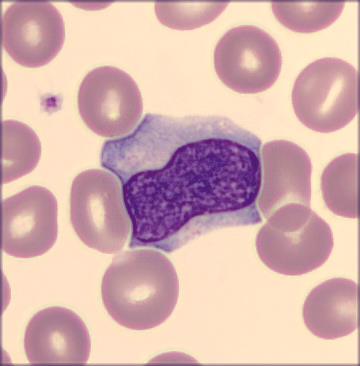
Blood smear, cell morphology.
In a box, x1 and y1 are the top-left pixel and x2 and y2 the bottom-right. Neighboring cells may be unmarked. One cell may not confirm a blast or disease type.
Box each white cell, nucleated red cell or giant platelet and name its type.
Hyperbasophilic/activated lymphocyte: x1=99 y1=113 x2=264 y2=254